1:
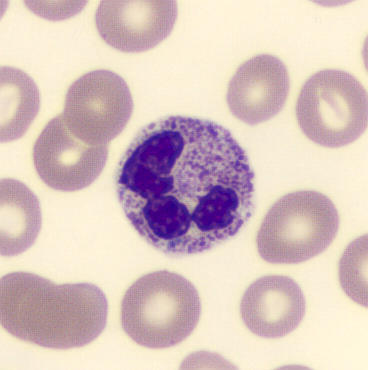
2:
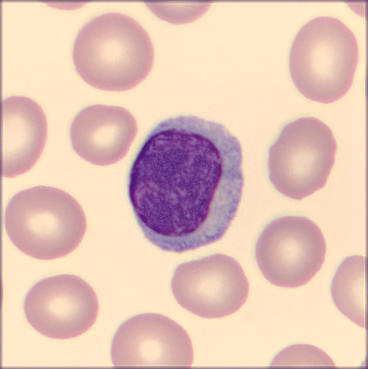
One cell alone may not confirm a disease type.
Stained blood films; one typed cell per picture, not always from one patient.
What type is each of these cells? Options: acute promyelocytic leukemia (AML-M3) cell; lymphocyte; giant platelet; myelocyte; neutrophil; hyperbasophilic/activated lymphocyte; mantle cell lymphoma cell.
1: neutrophil
2: lymphocyte